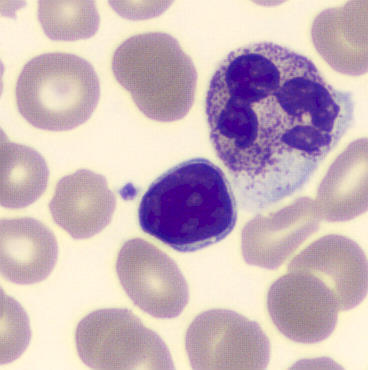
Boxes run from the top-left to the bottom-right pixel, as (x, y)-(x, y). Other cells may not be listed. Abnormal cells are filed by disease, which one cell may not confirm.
Microscope photo of a blood film.
Chronic lymphocytic leukemia cell: (136, 156)-(239, 252)
Neutrophil: (202, 43)-(359, 166)